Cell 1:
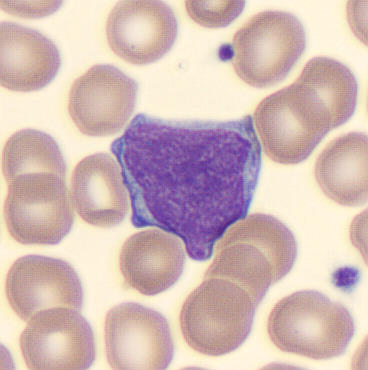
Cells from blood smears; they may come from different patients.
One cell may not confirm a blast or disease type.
Mantle cell lymphoma cell.
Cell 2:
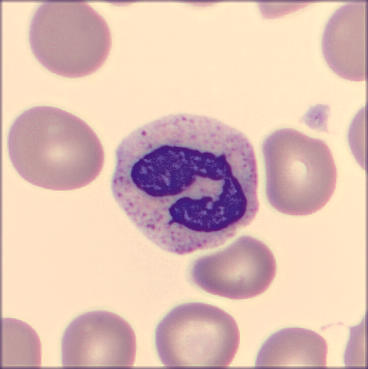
Neutrophil.
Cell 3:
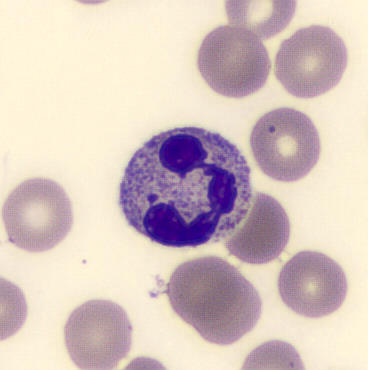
Neutrophil.
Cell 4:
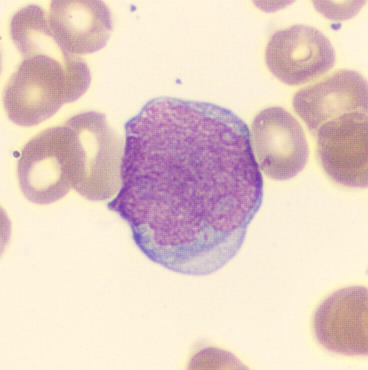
Acute promyelocytic leukemia (AML-M3) cell.
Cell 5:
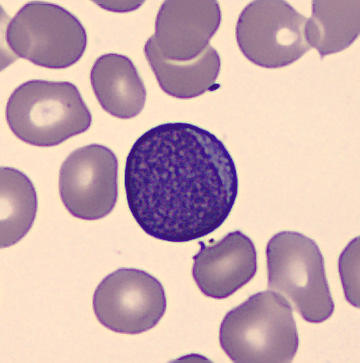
Undifferentiated blast.
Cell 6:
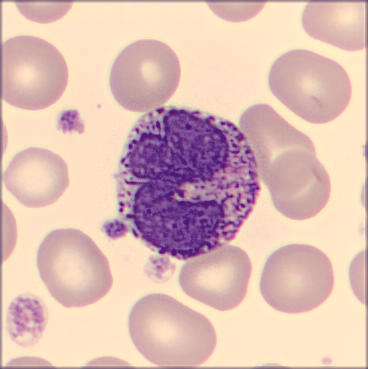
Basophil.